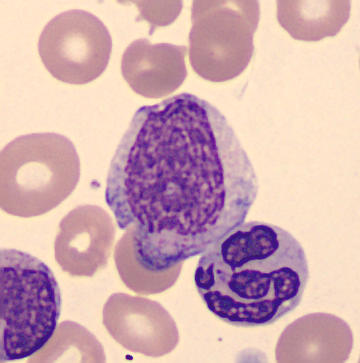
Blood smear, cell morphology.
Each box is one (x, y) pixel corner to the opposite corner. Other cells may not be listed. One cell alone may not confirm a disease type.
(104, 91) to (256, 269): myelocyte